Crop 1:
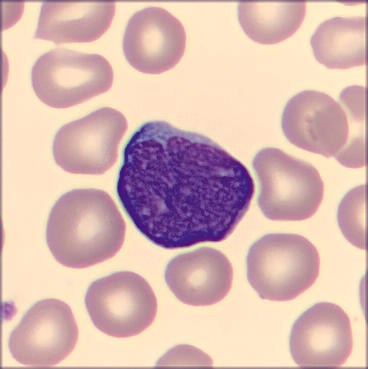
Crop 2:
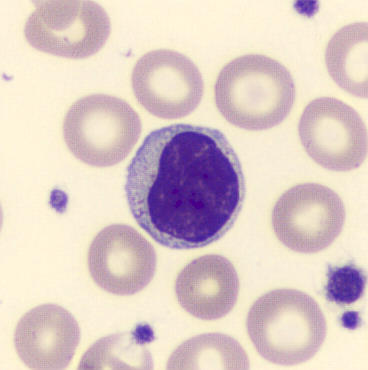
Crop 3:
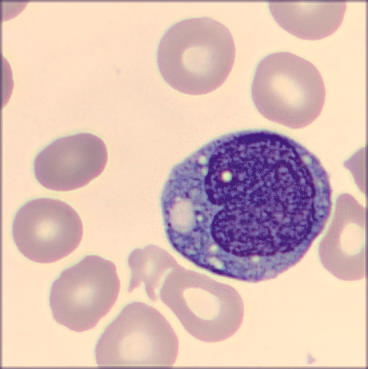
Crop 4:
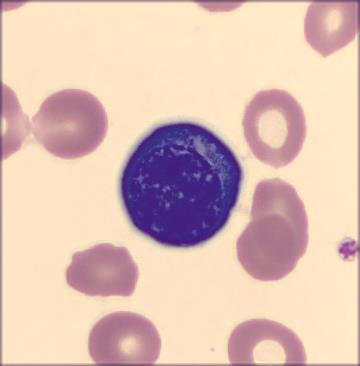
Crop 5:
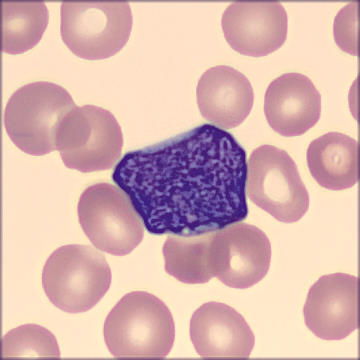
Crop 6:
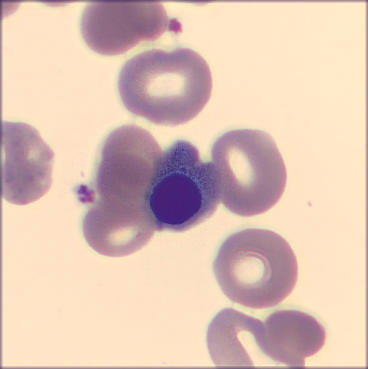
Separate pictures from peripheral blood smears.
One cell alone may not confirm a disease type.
Crop 1: lymphoblast
Crop 2: lymphocyte
Crop 3: monocyte
Crop 4: erythroblast
Crop 5: lymphoblast
Crop 6: erythroblast